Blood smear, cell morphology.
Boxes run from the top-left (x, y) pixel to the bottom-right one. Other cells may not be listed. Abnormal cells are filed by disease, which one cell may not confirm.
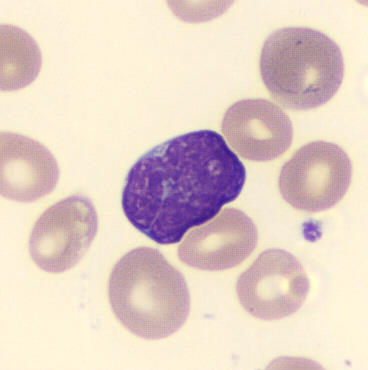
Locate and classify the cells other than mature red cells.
Mantle cell lymphoma cell: (119, 126) to (247, 246)